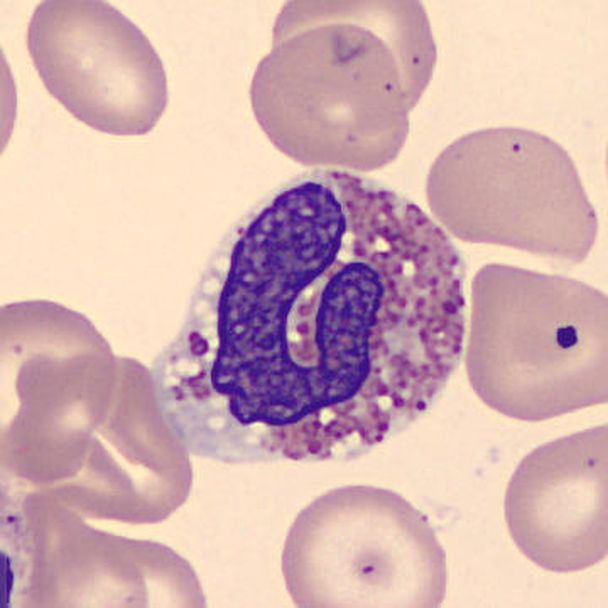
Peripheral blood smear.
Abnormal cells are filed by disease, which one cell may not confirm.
Eosinophil.